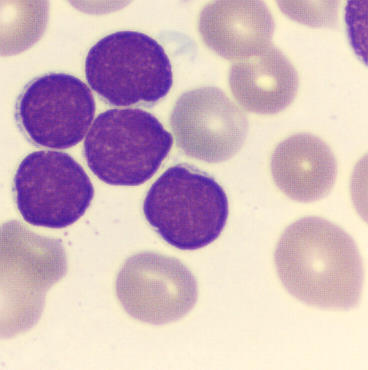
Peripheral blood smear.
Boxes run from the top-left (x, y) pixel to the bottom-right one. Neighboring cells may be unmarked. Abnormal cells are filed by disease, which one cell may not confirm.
Follicular lymphoma cell: (12, 69) to (94, 147)
Follicular lymphoma cell: (82, 28) to (175, 107)
Follicular lymphoma cell: (82, 106) to (173, 185)
Follicular lymphoma cell: (142, 161) to (230, 251)
4 cells are marked: follicular lymphoma cell (4).